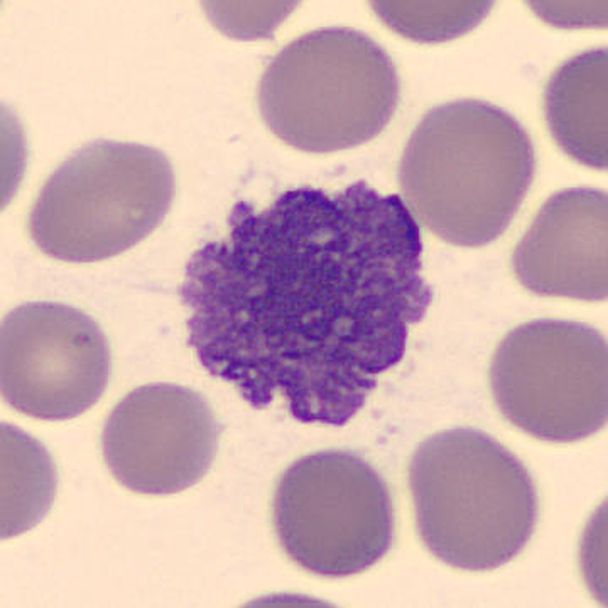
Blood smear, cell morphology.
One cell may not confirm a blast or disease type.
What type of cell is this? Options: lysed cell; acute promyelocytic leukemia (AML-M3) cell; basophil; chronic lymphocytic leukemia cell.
The cell is a lysed cell.